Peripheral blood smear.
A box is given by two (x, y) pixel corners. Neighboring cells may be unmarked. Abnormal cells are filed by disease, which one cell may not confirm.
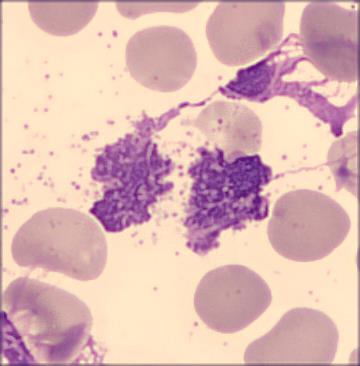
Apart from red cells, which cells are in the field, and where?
Lysed cell: (73, 76)-(291, 237)